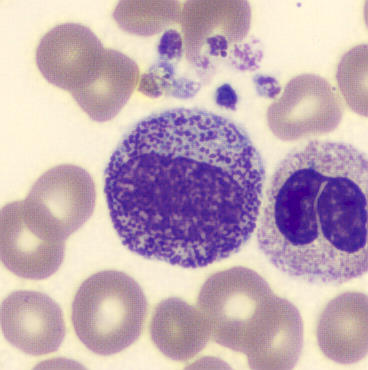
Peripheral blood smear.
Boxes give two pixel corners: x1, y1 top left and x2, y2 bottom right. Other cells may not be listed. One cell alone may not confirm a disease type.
x1=101 y1=106 x2=266 y2=270: promyelocyte
x1=257 y1=138 x2=367 y2=286: neutrophil